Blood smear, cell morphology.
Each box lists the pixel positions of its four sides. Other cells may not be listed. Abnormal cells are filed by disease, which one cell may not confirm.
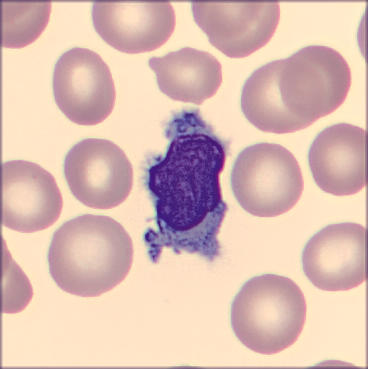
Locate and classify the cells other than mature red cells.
Lymphocyte: left=142, top=107, right=228, bottom=260